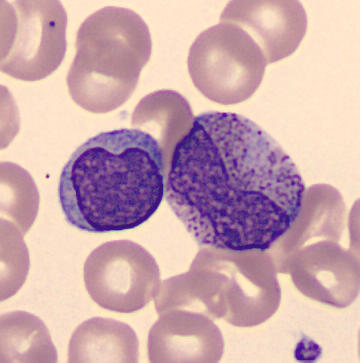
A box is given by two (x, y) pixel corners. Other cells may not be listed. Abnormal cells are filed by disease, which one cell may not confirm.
Peripheral blood smear.
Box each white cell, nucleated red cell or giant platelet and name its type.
Lymphocyte: (65, 137)-(162, 248)
Metamyelocyte: (165, 109)-(303, 255)